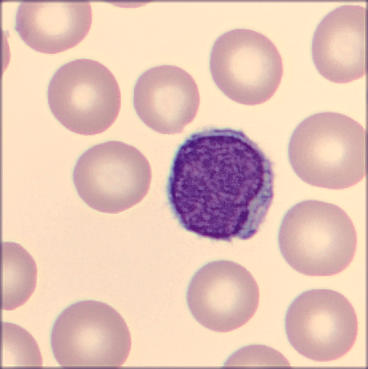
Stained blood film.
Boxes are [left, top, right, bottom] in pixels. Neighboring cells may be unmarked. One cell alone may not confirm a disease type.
Marginal zone lymphoma cell: [165, 125, 277, 243]